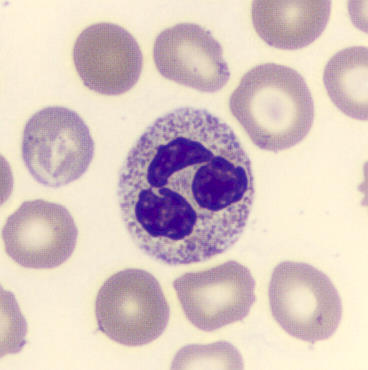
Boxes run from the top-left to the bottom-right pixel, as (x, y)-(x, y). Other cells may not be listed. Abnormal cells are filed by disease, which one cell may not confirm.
Stained blood film.
Neutrophil: (114, 105)-(259, 268)